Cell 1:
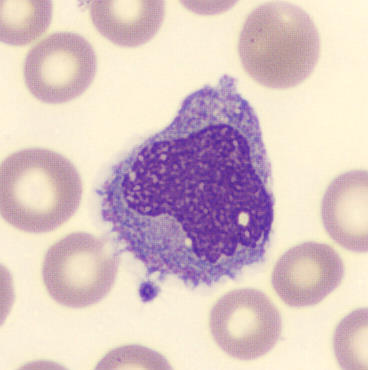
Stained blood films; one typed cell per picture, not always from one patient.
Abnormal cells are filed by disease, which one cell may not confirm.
Monocyte.
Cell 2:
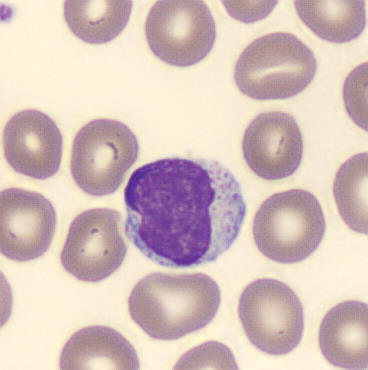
Large granular lymphocyte.